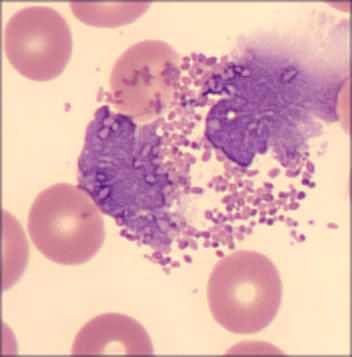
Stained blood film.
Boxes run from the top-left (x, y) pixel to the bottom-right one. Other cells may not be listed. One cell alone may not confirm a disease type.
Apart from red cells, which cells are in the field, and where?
Eosinophil: (79, 39) to (331, 302)